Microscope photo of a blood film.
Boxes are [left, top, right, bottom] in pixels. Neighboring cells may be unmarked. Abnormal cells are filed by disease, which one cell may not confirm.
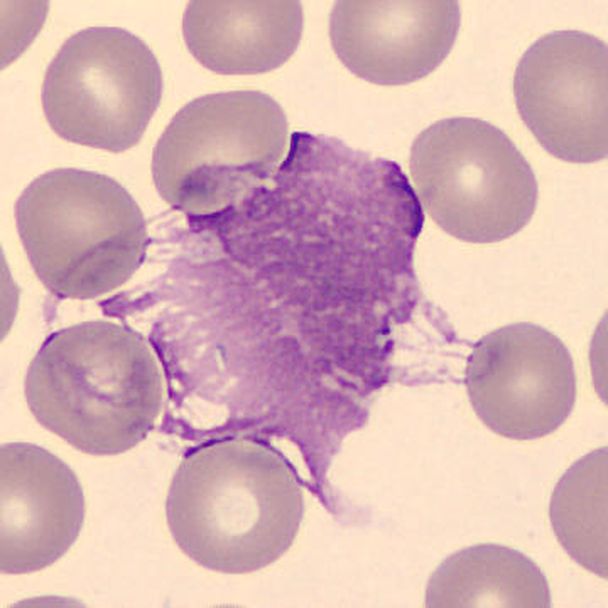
Lysed cell: [118, 121, 461, 484]